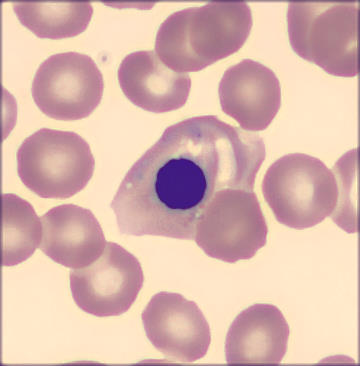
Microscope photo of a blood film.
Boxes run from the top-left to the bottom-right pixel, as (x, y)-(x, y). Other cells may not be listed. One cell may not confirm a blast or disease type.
Erythroblast: (110, 115)-(260, 243)